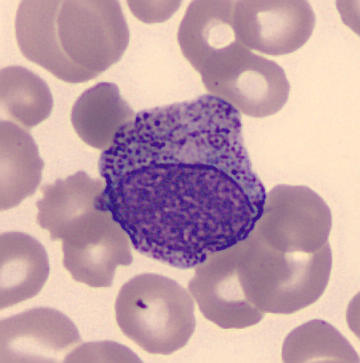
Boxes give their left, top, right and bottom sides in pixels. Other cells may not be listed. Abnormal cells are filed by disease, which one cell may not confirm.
Stained blood film.
Promyelocyte: left=96, top=96, right=265, bottom=269